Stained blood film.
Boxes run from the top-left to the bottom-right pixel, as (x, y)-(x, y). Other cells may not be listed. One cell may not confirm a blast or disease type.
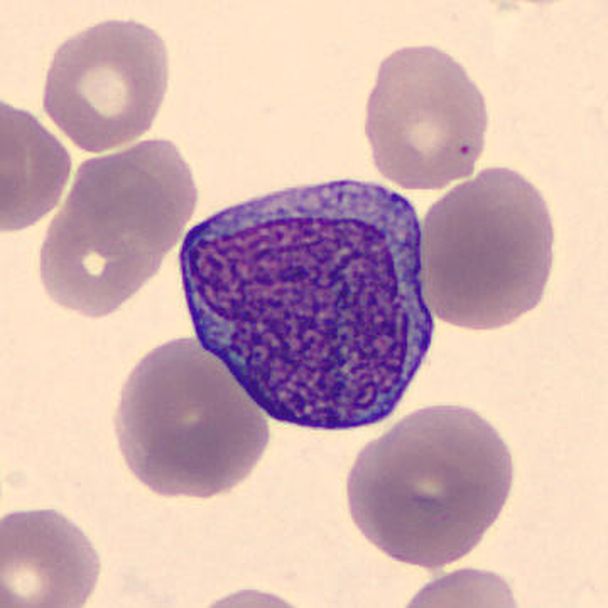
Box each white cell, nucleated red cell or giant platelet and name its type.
Myeloblast: (178, 175)-(437, 430)